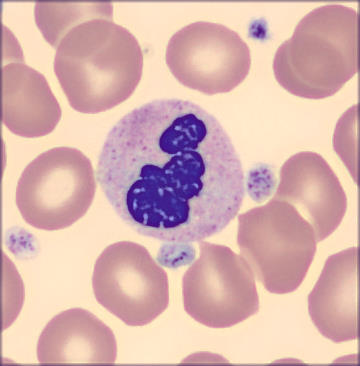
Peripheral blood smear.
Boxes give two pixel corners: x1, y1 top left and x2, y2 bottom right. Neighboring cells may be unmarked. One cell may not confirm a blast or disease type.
Neutrophil: x1=94 y1=99 x2=244 y2=243